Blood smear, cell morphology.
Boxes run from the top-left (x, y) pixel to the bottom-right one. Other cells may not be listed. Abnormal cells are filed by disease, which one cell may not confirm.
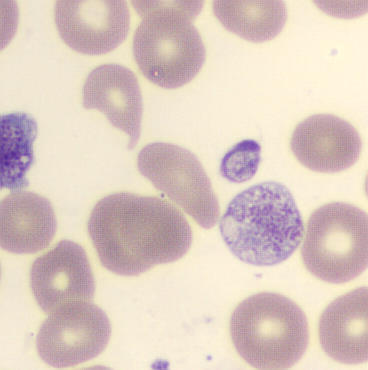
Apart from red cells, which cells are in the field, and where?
Giant platelet: (217, 179) to (306, 268)